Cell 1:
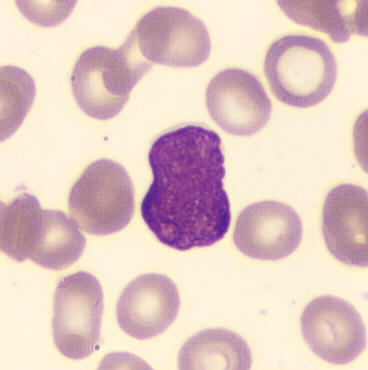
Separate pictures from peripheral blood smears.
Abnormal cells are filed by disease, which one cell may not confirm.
Lymphoblast.
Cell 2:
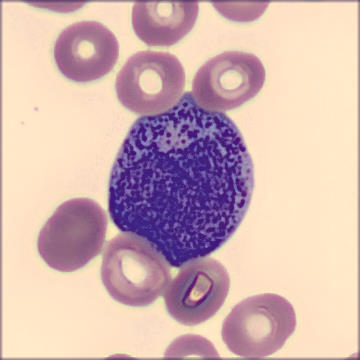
Acute promyelocytic leukemia (AML-M3) cell.